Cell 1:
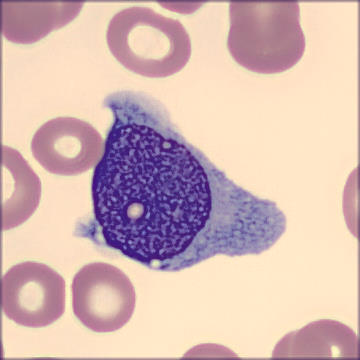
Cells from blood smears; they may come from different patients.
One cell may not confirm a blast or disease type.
Myeloblast.
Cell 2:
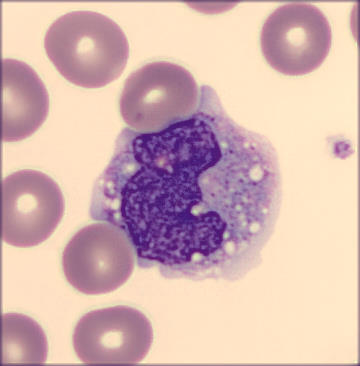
Monocyte.